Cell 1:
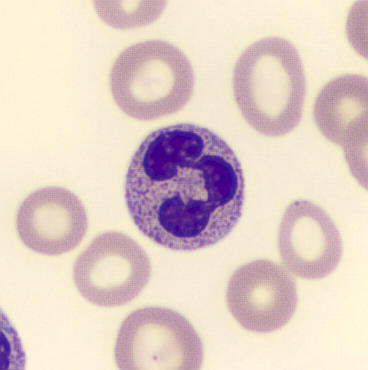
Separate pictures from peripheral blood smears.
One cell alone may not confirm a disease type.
Neutrophil.
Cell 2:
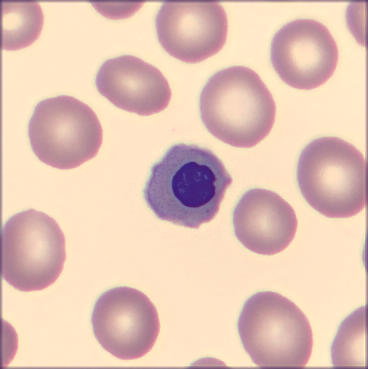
Erythroblast.
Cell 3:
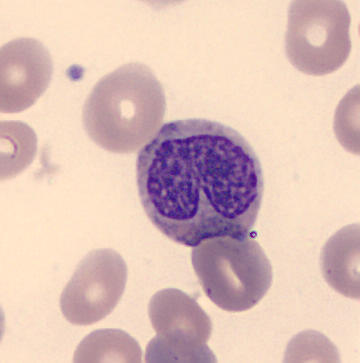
Metamyelocyte.
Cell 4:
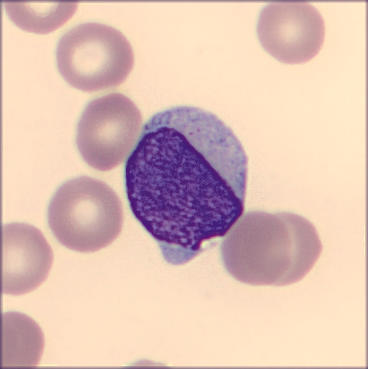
Undifferentiated blast.